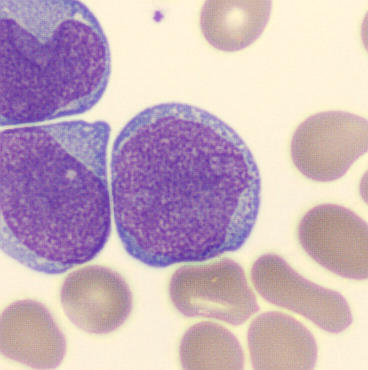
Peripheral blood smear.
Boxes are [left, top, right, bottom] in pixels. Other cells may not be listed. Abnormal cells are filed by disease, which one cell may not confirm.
3 cells are marked: monoblast (3).
Monoblast: [0, 2, 119, 101]
Monoblast: [0, 133, 99, 297]
Monoblast: [108, 99, 264, 269]